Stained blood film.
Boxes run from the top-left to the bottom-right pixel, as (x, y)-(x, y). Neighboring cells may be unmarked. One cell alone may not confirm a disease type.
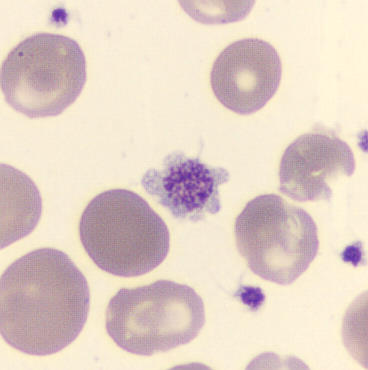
Giant platelet: (129, 140)-(226, 222)